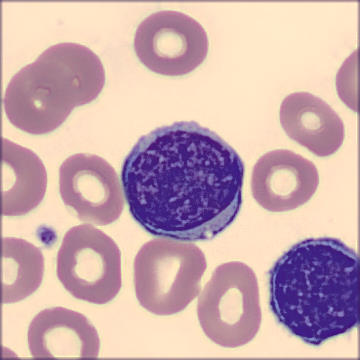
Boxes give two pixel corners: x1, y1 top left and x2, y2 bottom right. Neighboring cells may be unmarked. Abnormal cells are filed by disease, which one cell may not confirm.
Stained blood film.
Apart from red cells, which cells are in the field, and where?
Lymphocyte: x1=120 y1=118 x2=246 y2=244
Lymphocyte: x1=265 y1=233 x2=359 y2=347